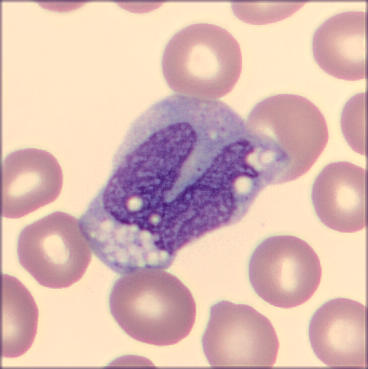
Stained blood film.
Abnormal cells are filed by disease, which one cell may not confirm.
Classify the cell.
The cell is a monocyte.